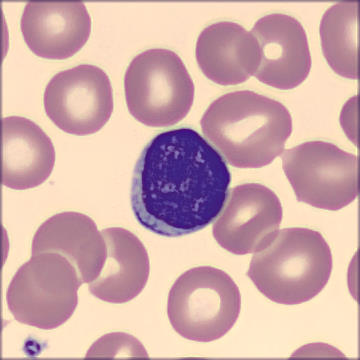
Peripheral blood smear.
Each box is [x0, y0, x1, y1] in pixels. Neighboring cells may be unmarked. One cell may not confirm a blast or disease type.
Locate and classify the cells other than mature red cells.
Chronic lymphocytic leukemia cell: [129, 126, 231, 238]